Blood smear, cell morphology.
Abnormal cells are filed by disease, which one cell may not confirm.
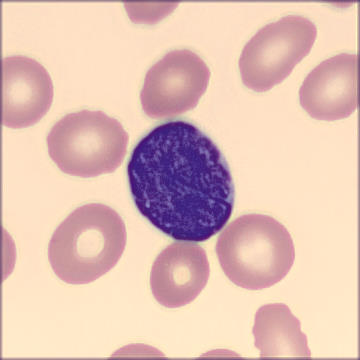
Undifferentiated blast.